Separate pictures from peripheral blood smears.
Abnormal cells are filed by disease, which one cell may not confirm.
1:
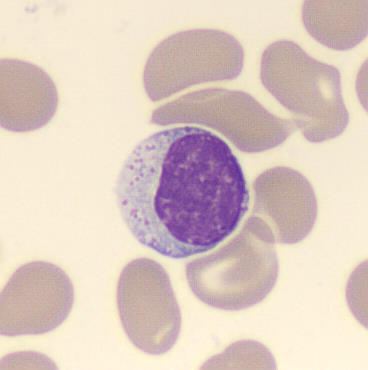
Large granular lymphocyte.
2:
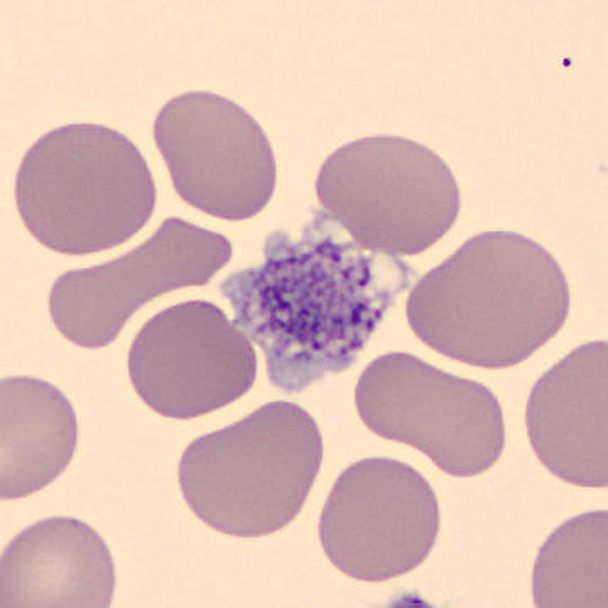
Giant platelet.
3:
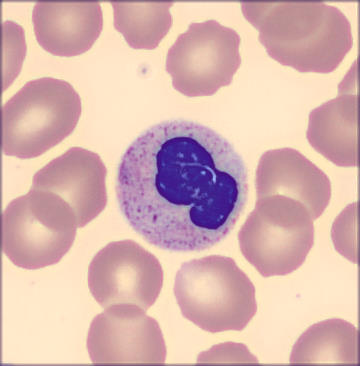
Neutrophil.
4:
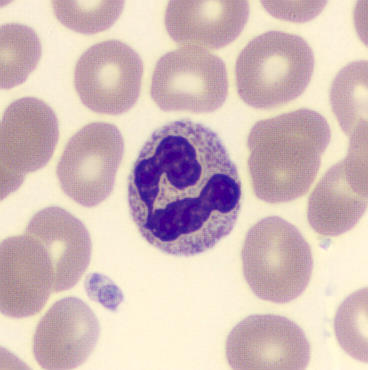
Neutrophil.